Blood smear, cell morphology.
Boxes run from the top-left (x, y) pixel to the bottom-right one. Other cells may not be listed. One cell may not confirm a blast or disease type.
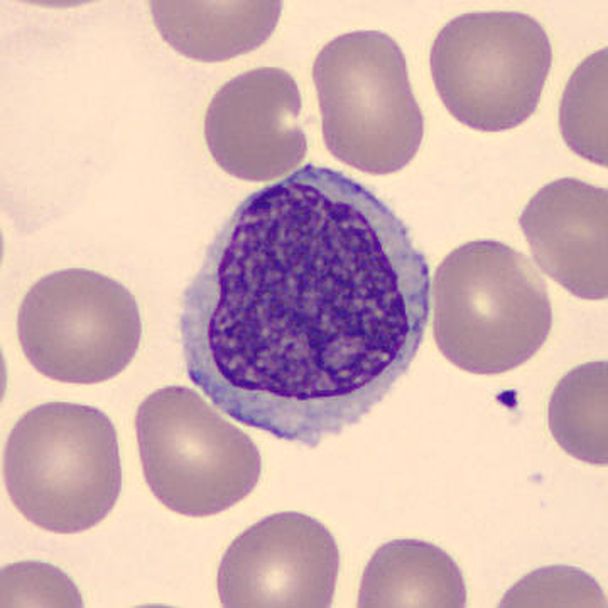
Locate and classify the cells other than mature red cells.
Marginal zone lymphoma cell: (179, 164) to (432, 446)